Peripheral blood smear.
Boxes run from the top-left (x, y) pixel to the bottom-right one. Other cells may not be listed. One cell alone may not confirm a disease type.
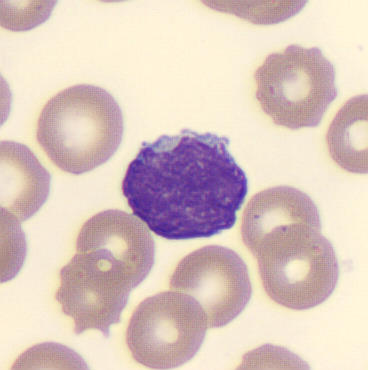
(121, 125) to (250, 242): marginal zone lymphoma cell